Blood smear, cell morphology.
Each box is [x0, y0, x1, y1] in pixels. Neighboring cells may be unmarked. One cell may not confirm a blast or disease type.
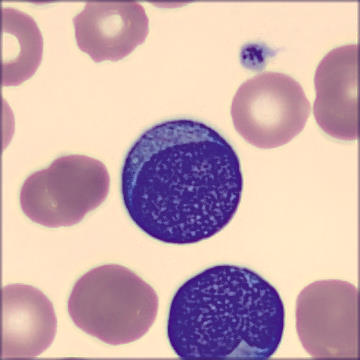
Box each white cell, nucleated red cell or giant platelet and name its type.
Myeloblast: [119, 116, 246, 246]
Myeloblast: [163, 262, 288, 359]